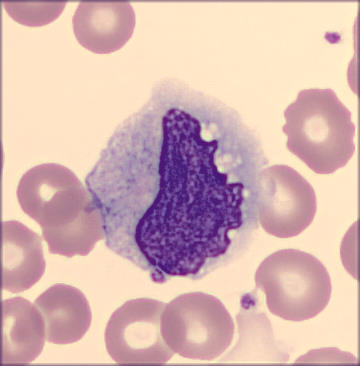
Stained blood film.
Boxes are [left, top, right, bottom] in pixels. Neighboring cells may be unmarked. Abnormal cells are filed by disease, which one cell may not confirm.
Monocyte: [85, 81, 264, 284]